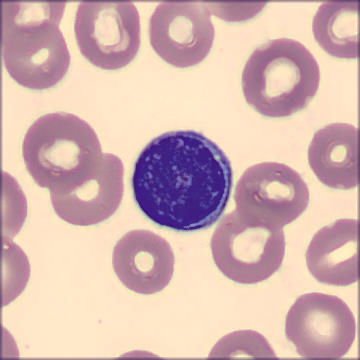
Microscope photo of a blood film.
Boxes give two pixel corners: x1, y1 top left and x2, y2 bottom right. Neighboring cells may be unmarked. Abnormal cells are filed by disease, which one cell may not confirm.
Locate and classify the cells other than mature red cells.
Lymphocyte: x1=130 y1=128 x2=232 y2=232